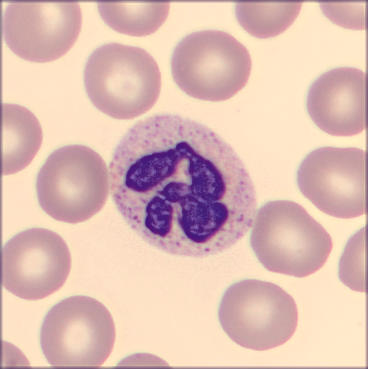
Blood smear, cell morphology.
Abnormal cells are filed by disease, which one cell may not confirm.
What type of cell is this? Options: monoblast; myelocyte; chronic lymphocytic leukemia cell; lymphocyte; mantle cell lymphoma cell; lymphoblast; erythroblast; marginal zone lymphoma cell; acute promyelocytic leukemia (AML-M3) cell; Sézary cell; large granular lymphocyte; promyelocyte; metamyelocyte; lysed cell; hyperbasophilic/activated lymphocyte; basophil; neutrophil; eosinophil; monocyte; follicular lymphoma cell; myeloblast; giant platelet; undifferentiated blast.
This is a neutrophil.